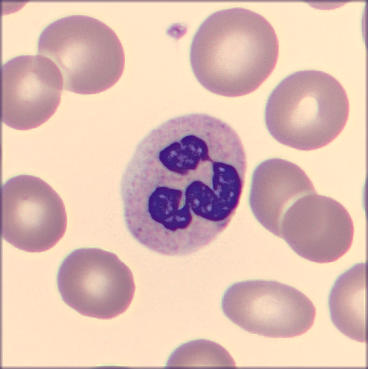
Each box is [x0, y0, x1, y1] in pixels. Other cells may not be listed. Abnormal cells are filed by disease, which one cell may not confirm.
Blood smear, cell morphology.
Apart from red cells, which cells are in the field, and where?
Neutrophil: [118, 113, 247, 258]